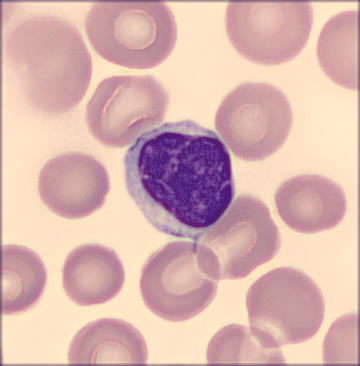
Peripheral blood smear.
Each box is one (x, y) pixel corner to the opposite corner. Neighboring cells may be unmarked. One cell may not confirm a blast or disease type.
(123, 117) to (234, 237): chronic lymphocytic leukemia cell